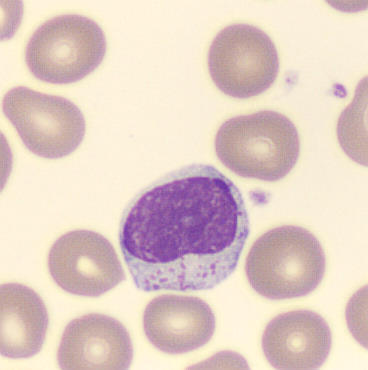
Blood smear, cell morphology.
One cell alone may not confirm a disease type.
This is a large granular lymphocyte.